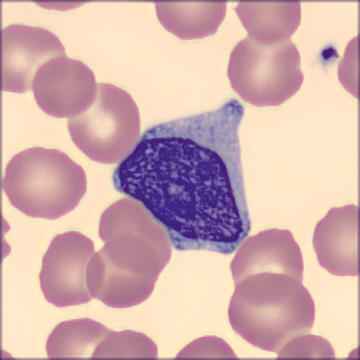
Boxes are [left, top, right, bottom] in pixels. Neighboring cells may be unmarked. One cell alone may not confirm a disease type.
Peripheral blood smear.
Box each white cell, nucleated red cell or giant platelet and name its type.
Chronic lymphocytic leukemia cell: [113, 101, 252, 255]